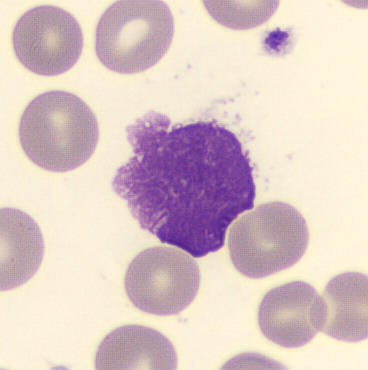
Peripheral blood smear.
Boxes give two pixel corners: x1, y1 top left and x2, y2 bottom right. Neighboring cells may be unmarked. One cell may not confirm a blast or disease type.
x1=110 y1=108 x2=257 y2=257: lysed cell